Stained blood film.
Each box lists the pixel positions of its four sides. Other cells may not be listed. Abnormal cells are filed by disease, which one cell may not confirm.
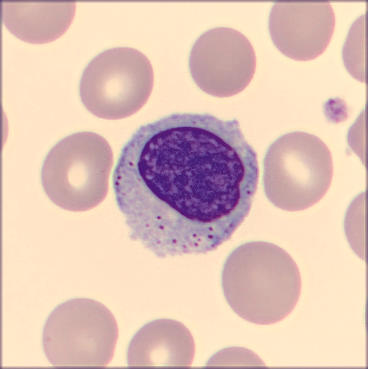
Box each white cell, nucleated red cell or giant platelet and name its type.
Large granular lymphocyte: left=113, top=108, right=258, bottom=258